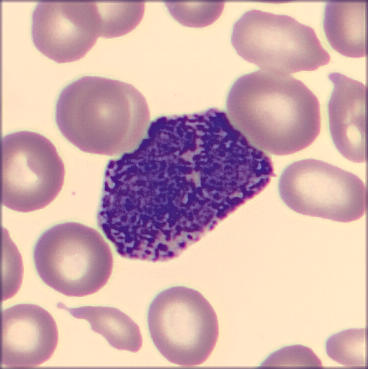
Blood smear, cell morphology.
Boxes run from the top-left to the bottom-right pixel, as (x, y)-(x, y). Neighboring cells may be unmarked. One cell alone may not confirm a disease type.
Basophil: (94, 106)-(274, 265)